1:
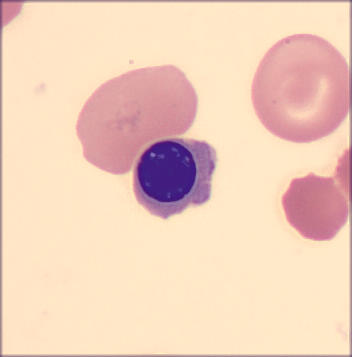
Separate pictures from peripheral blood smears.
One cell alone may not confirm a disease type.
Erythroblast.
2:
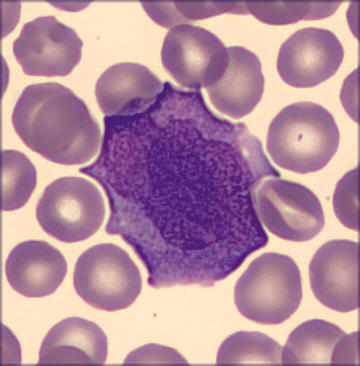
Acute promyelocytic leukemia (AML-M3) cell.
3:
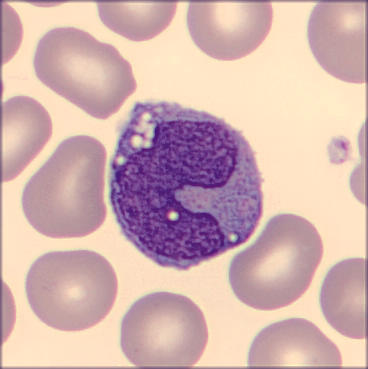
Monocyte.
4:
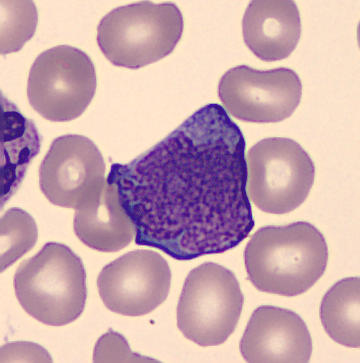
Myeloblast.
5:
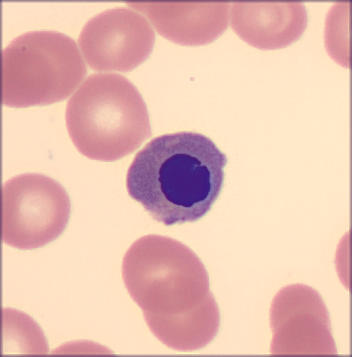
Erythroblast.
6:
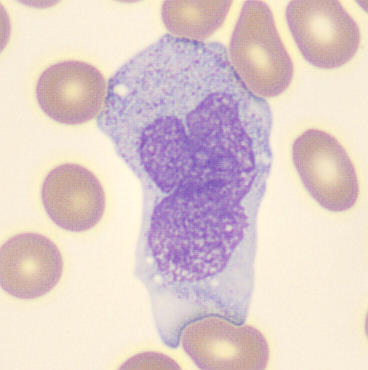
Monocyte.